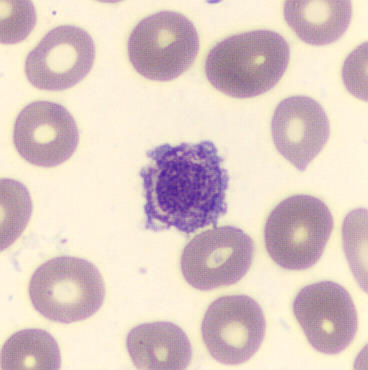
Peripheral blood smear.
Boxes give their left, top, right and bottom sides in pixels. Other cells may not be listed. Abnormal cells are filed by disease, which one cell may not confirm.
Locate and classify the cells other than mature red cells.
Giant platelet: left=136, top=137, right=230, bottom=236